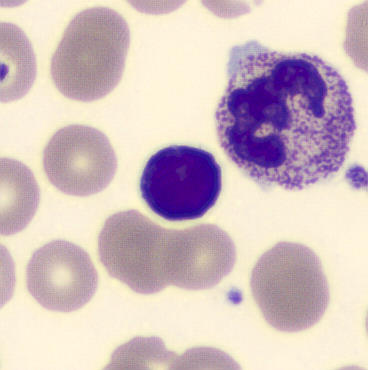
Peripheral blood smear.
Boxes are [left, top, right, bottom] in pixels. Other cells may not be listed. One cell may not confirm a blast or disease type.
[136, 141, 225, 221]: chronic lymphocytic leukemia cell
[204, 48, 357, 176]: neutrophil